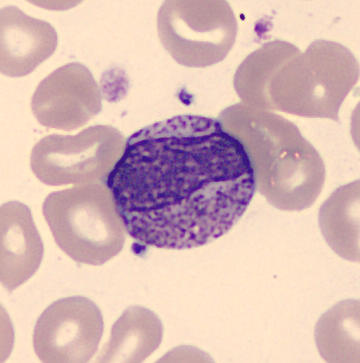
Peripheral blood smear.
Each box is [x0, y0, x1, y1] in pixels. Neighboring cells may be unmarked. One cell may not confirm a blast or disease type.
[104, 113, 257, 254]: metamyelocyte